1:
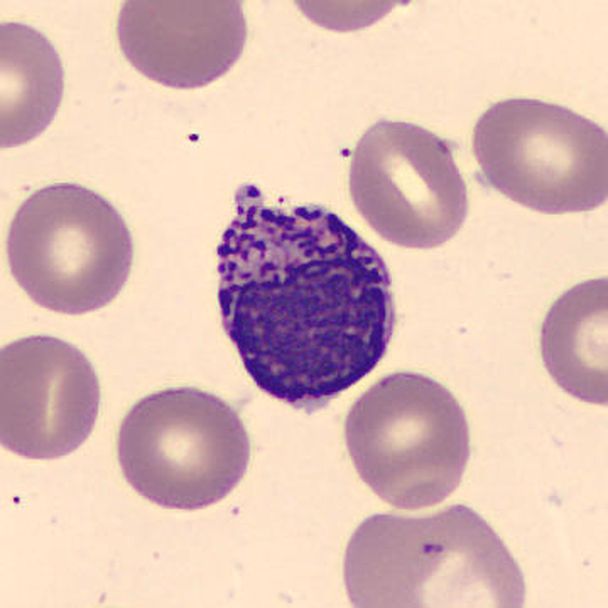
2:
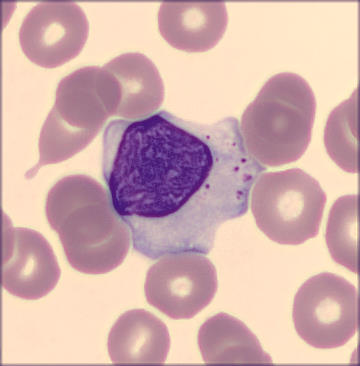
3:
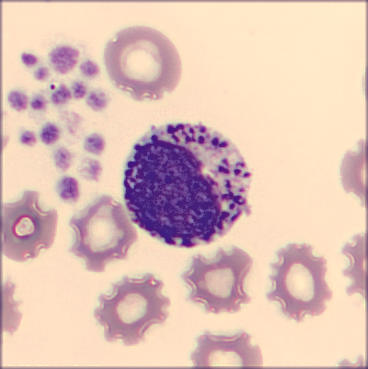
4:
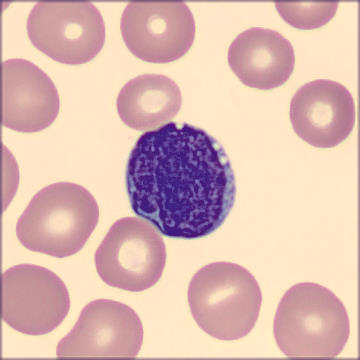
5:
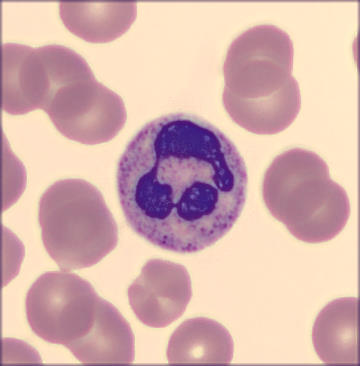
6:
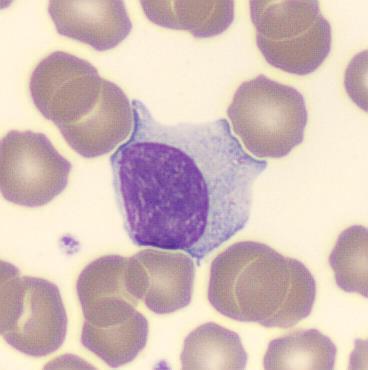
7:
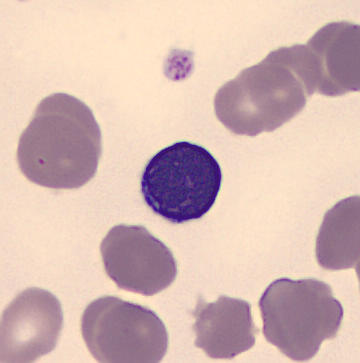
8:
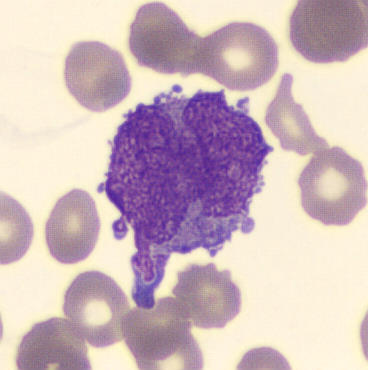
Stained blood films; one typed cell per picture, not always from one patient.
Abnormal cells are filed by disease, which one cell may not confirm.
1: basophil
2: large granular lymphocyte
3: basophil
4: undifferentiated blast
5: neutrophil
6: large granular lymphocyte
7: lymphocyte
8: acute promyelocytic leukemia (AML-M3) cell